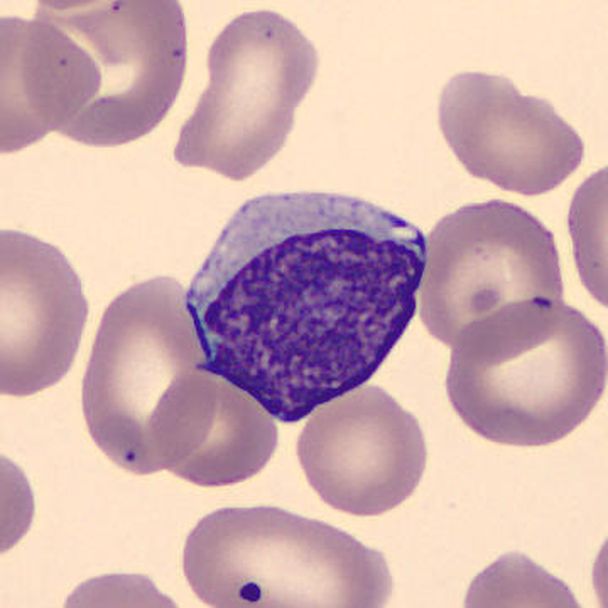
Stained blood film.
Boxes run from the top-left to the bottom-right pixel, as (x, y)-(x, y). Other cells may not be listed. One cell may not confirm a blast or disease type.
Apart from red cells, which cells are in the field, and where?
Undifferentiated blast: (186, 187)-(426, 421)